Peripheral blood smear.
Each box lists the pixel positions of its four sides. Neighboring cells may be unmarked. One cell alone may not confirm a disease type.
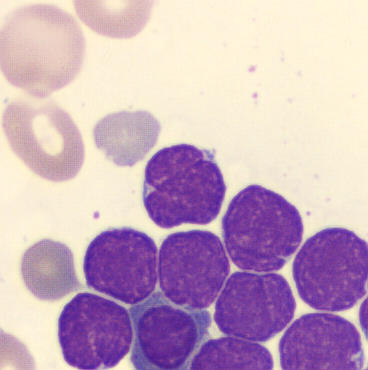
left=57, top=308, right=113, bottom=368: follicular lymphoma cell
left=82, top=226, right=160, bottom=303: follicular lymphoma cell
left=122, top=313, right=192, bottom=370: erythroblast
left=140, top=141, right=226, bottom=230: follicular lymphoma cell
left=158, top=228, right=228, bottom=307: follicular lymphoma cell
left=212, top=269, right=298, bottom=341: follicular lymphoma cell
left=221, top=182, right=303, bottom=272: follicular lymphoma cell
left=280, top=224, right=357, bottom=320: follicular lymphoma cell
8 cells are marked: follicular lymphoma cell (7) and erythroblast (1).